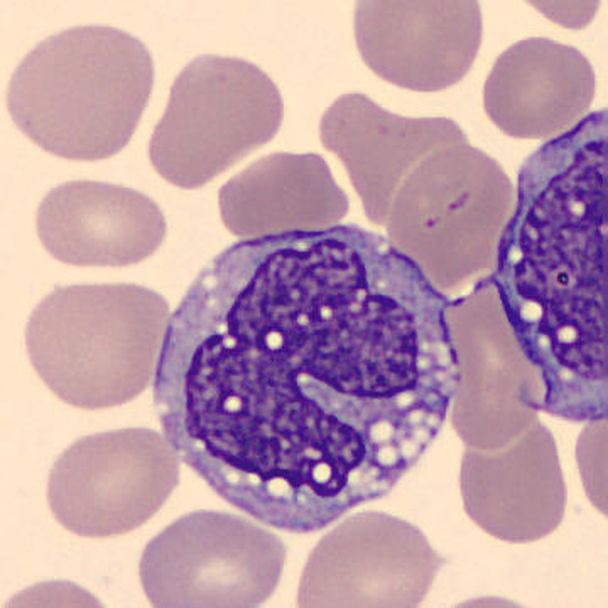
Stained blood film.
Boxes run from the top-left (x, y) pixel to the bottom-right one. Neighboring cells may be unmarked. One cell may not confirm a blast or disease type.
Monocyte: (153, 220) to (456, 539)
Monocyte: (494, 105) to (606, 431)